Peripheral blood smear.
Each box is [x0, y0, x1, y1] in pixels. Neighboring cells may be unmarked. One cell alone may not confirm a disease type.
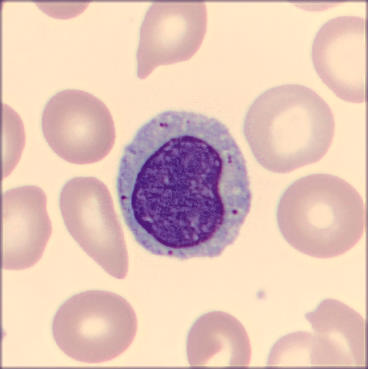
[114, 107, 251, 260]: large granular lymphocyte